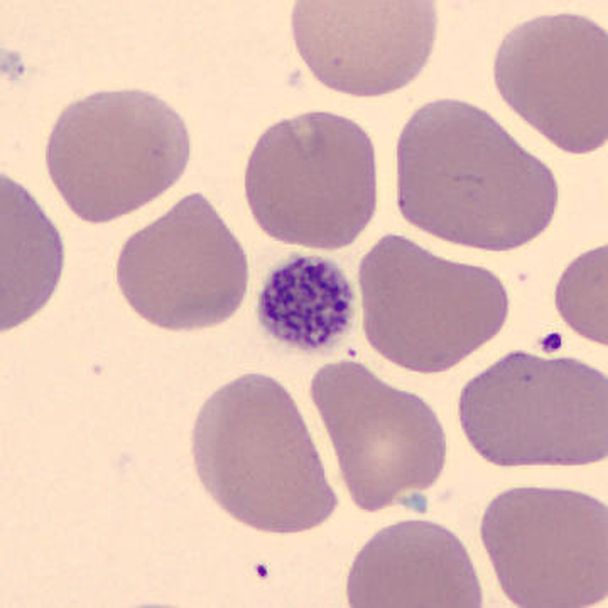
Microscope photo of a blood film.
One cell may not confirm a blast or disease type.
Classified as a giant platelet.